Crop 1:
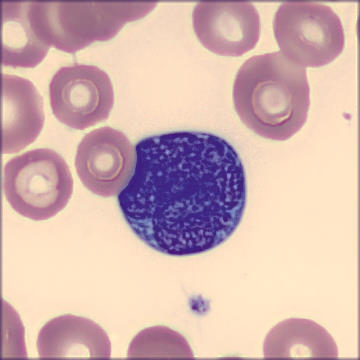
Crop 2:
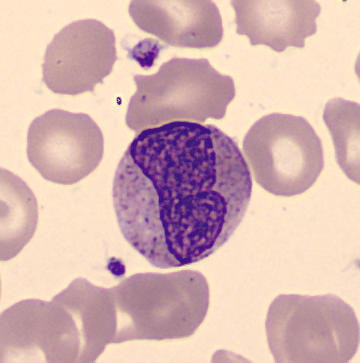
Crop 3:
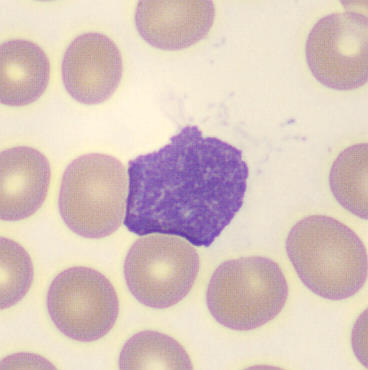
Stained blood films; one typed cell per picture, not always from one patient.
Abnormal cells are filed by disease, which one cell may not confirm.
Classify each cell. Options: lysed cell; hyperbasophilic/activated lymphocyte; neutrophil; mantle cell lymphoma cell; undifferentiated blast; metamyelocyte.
Crop 1: undifferentiated blast
Crop 2: metamyelocyte
Crop 3: lysed cell